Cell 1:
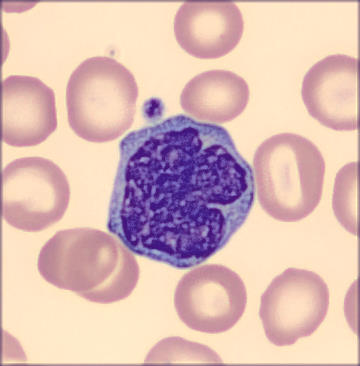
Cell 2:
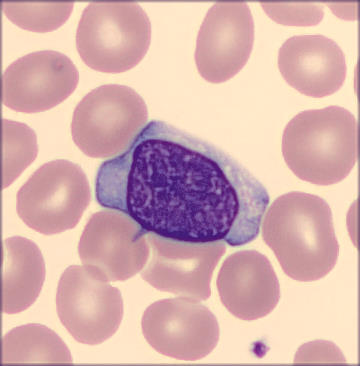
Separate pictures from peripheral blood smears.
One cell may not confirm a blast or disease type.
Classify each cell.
Cell 1: follicular lymphoma cell
Cell 2: hyperbasophilic/activated lymphocyte